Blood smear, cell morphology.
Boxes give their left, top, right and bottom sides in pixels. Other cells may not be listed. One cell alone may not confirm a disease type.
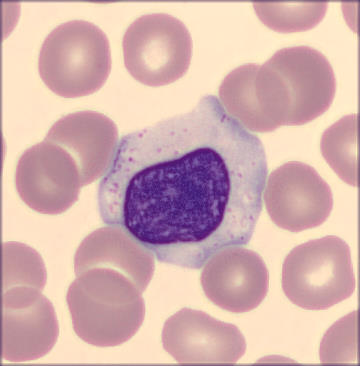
Large granular lymphocyte: left=96, top=100, right=269, bottom=271